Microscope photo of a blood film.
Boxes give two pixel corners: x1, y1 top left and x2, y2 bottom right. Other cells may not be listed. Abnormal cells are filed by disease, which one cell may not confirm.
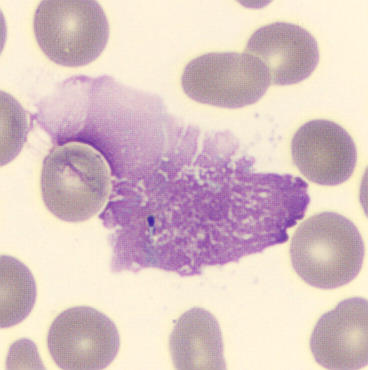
Lysed cell: x1=102 y1=121 x2=309 y2=280